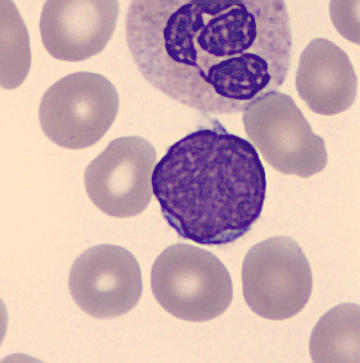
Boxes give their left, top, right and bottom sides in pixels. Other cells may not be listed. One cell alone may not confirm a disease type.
Stained blood film.
Mantle cell lymphoma cell: left=151, top=123, right=266, bottom=248